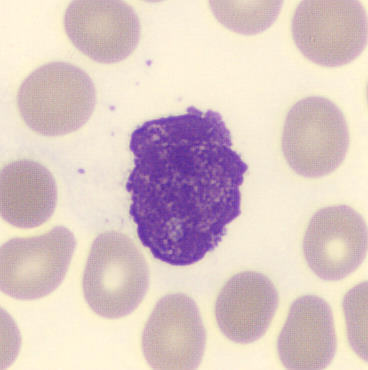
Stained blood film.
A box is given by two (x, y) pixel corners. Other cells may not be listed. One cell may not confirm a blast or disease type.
Lysed cell: (125, 107)-(249, 269)